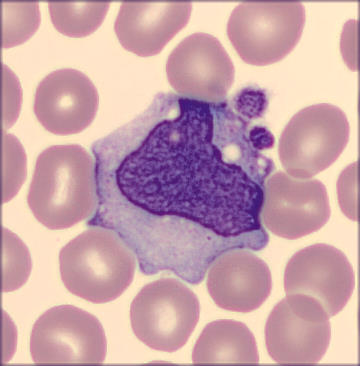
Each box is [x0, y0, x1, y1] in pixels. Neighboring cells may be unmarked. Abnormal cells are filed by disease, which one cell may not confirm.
Microscope photo of a blood film.
Monocyte: [85, 88, 269, 286]